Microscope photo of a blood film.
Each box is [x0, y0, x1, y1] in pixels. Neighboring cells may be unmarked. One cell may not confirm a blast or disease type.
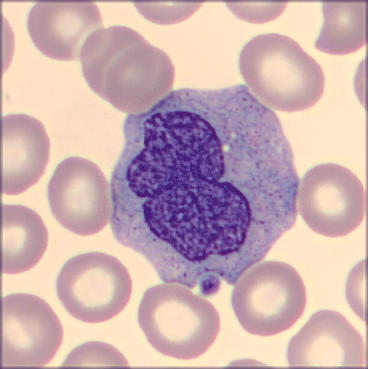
[108, 82, 296, 292]: monocyte